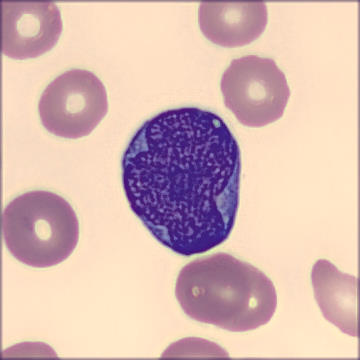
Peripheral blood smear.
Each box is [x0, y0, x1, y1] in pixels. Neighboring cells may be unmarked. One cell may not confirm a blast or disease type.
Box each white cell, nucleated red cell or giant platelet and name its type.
Undifferentiated blast: [119, 104, 245, 256]